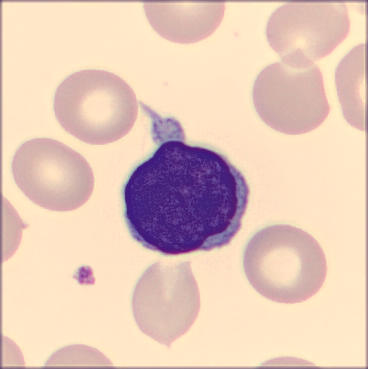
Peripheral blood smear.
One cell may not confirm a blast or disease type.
This is a Sézary cell.